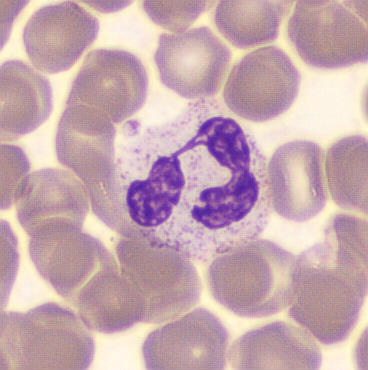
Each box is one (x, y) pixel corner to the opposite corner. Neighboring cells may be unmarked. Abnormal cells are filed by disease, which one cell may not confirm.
Peripheral blood smear.
Neutrophil: (114, 98) to (271, 262)